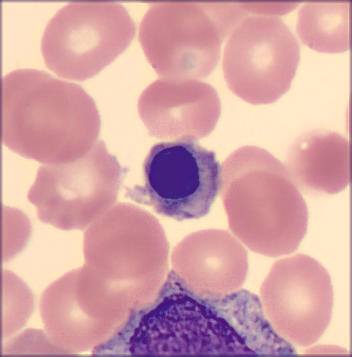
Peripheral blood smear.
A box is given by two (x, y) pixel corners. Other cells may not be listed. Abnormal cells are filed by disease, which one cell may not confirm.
Erythroblast: (140, 139)-(221, 219)